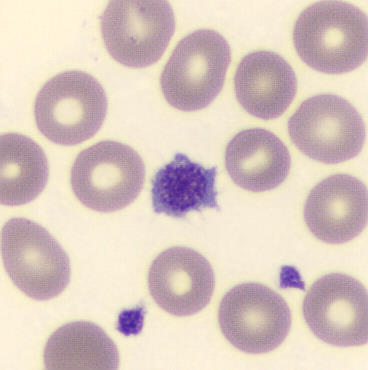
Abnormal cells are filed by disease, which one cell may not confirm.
Stained blood film.
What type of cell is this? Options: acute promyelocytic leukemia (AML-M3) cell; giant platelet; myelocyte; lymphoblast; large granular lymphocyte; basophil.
Giant platelet.